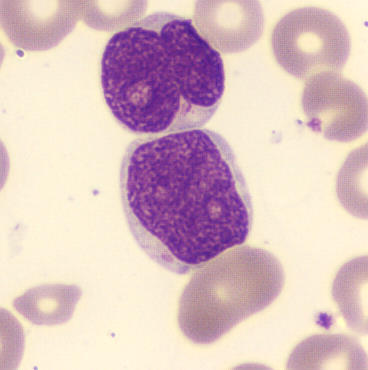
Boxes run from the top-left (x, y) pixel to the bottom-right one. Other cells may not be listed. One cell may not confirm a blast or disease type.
Microscope photo of a blood film.
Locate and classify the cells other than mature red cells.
Myeloblast: (96, 11) to (227, 136)
Myeloblast: (117, 125) to (255, 277)